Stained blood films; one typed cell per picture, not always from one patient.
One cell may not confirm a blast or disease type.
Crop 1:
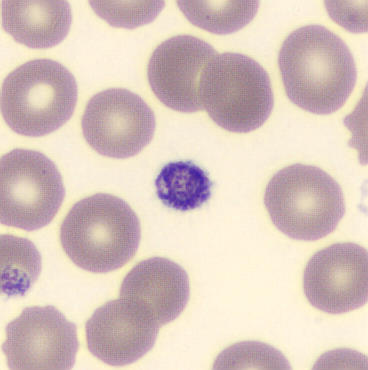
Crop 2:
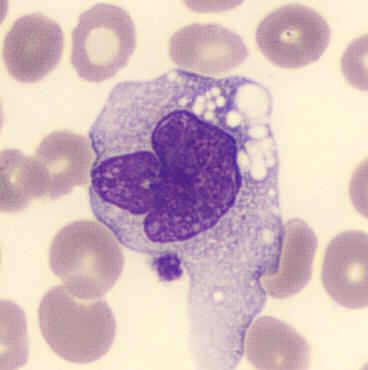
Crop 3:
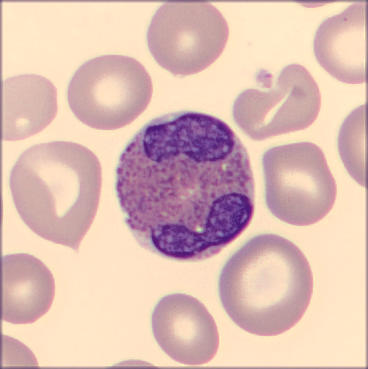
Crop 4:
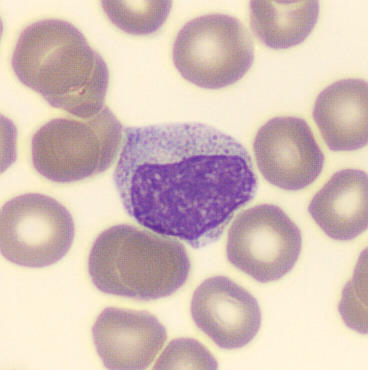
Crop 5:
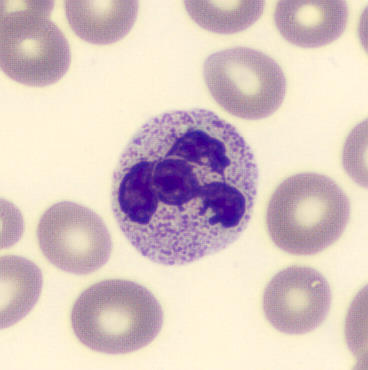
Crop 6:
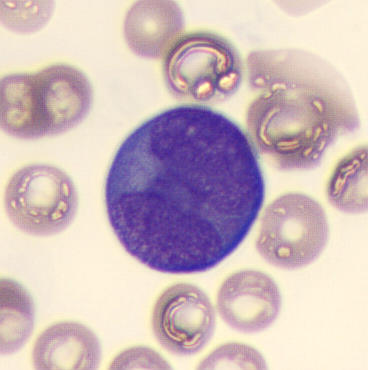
Crop 1: giant platelet
Crop 2: monocyte
Crop 3: eosinophil
Crop 4: large granular lymphocyte
Crop 5: neutrophil
Crop 6: acute promyelocytic leukemia (AML-M3) cell